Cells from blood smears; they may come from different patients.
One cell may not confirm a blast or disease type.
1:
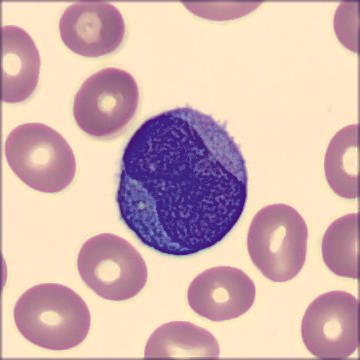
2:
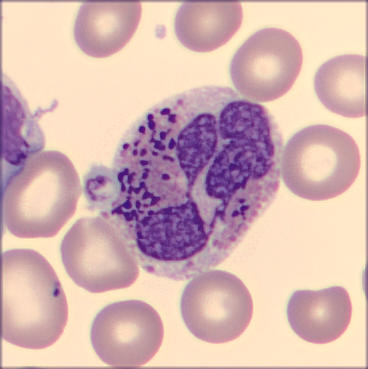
1: acute promyelocytic leukemia (AML-M3) cell
2: basophil